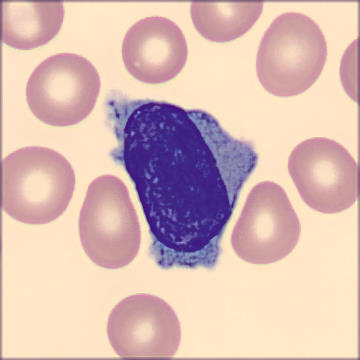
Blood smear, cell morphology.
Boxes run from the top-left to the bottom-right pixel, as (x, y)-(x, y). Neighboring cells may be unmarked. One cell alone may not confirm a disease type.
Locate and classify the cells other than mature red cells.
Hyperbasophilic/activated lymphocyte: (107, 91)-(256, 265)